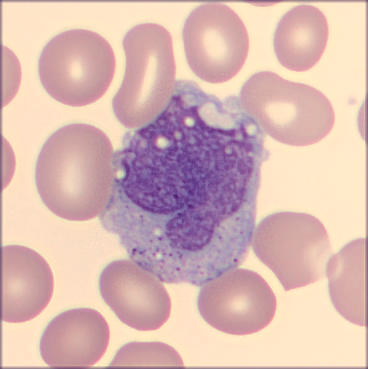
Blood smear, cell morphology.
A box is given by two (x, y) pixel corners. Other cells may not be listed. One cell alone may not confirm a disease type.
(98, 78)-(268, 289): monocyte